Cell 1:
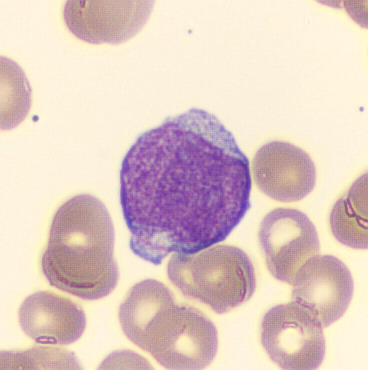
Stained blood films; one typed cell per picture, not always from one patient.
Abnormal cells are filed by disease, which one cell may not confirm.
Acute promyelocytic leukemia (AML-M3) cell.
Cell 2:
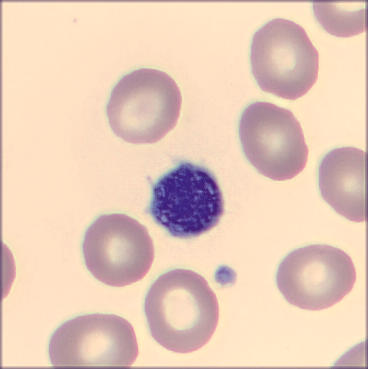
Giant platelet.
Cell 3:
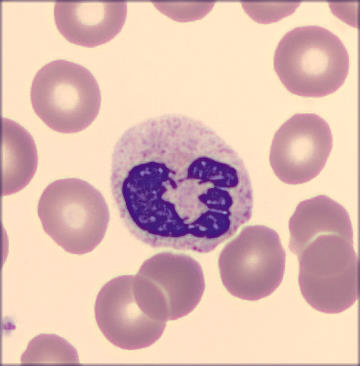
Neutrophil.
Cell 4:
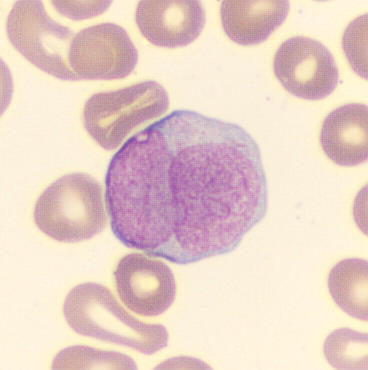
Acute promyelocytic leukemia (AML-M3) cell.
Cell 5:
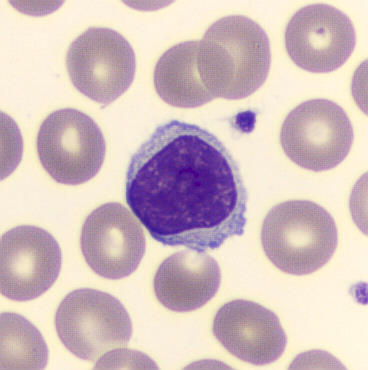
Chronic lymphocytic leukemia cell.
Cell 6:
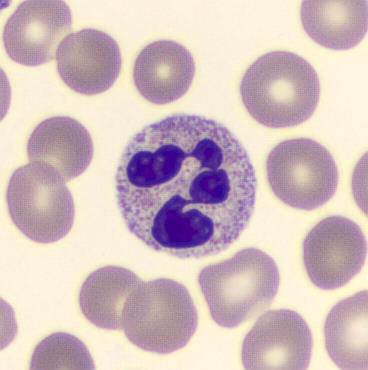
Neutrophil.
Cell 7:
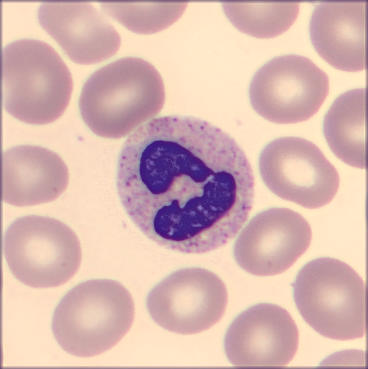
Neutrophil.
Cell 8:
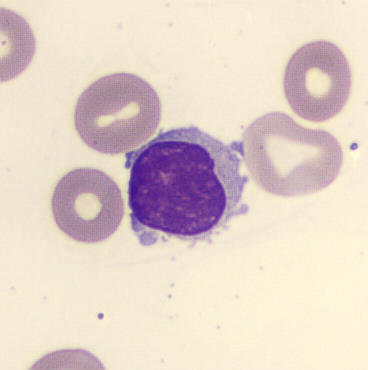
Lymphocyte.